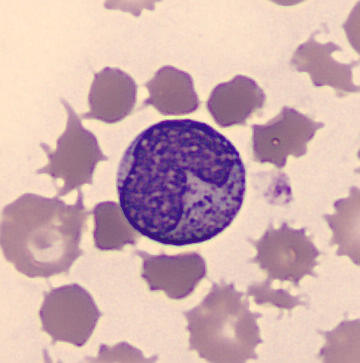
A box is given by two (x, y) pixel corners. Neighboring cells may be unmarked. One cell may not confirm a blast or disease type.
Microscope photo of a blood film.
Metamyelocyte: (114, 116)-(249, 248)